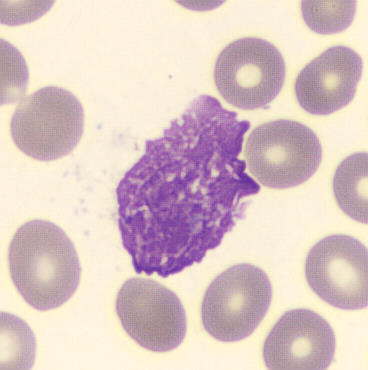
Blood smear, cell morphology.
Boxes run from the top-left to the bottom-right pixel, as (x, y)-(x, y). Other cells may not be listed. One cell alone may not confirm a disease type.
Lysed cell: (112, 96)-(260, 279)